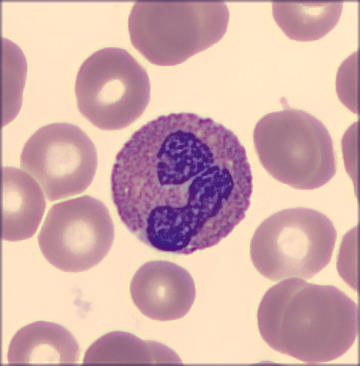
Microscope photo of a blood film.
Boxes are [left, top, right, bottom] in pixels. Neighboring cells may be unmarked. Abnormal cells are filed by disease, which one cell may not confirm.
Eosinophil: [109, 108, 253, 256]